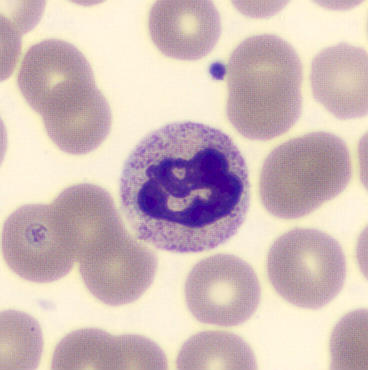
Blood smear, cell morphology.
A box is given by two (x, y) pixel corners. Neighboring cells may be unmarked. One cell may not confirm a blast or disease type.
Neutrophil: (118, 119)-(254, 256)